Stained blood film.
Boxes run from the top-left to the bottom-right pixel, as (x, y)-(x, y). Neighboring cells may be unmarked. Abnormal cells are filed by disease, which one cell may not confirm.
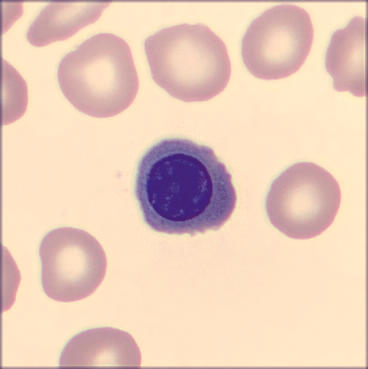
(133, 135)-(236, 237): erythroblast